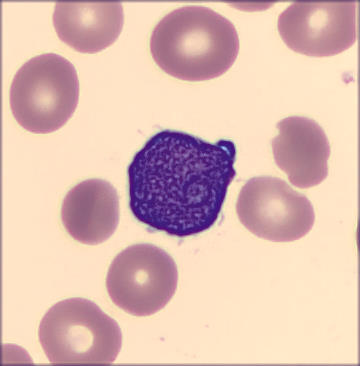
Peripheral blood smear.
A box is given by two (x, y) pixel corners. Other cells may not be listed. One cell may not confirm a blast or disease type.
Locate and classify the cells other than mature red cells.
Lymphoblast: (125, 127)-(238, 238)